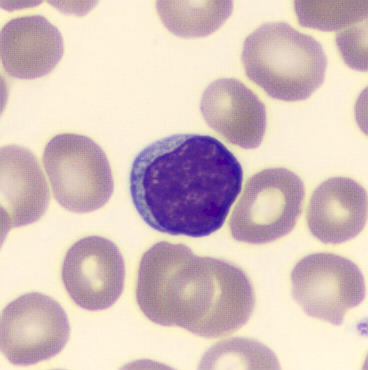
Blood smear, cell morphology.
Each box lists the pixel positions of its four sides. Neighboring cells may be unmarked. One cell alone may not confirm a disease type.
left=127, top=131, right=244, bottom=239: marginal zone lymphoma cell